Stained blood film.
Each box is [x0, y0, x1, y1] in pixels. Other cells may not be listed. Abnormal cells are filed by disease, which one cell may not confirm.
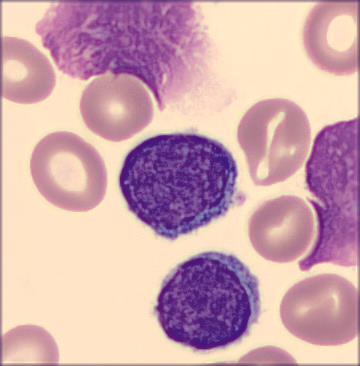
[34, 0, 195, 105]: lysed cell
[118, 131, 240, 240]: chronic lymphocytic leukemia cell
[152, 248, 262, 351]: chronic lymphocytic leukemia cell
[277, 118, 360, 248]: lysed cell
4 cells are marked: lysed cell (2) and chronic lymphocytic leukemia cell (2).